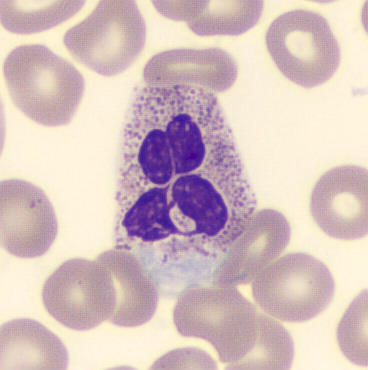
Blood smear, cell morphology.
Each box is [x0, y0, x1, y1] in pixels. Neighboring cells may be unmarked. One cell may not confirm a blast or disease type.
Neutrophil: [112, 76, 257, 298]